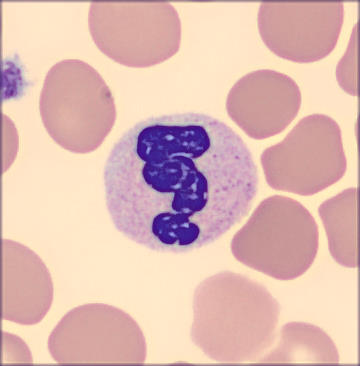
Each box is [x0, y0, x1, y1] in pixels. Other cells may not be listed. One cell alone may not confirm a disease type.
Blood smear, cell morphology.
Neutrophil: [101, 106, 256, 256]